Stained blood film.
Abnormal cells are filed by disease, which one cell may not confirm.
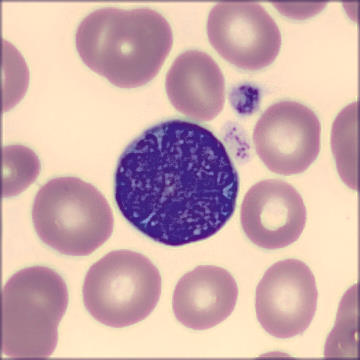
Undifferentiated blast.